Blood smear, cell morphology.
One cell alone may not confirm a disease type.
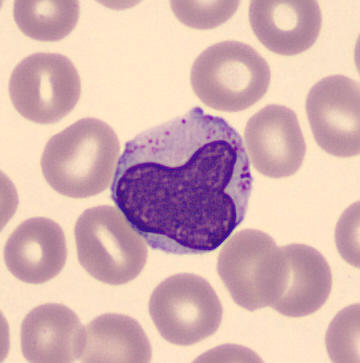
Cell type: large granular lymphocyte.